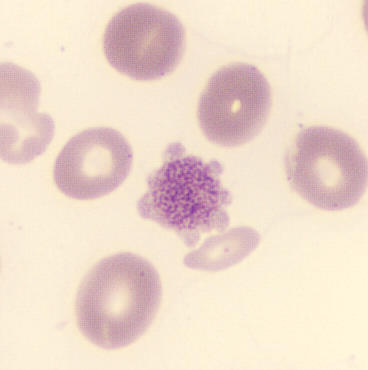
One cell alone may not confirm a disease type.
Stained blood film.
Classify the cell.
Giant platelet.